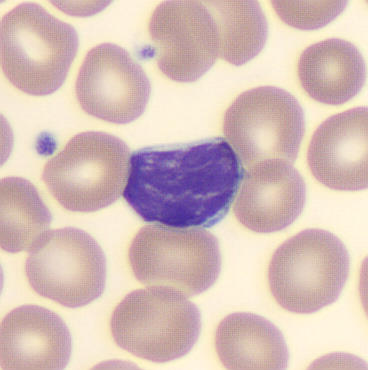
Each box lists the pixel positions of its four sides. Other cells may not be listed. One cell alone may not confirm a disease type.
Blood smear, cell morphology.
Chronic lymphocytic leukemia cell: left=124, top=134, right=244, bottom=228